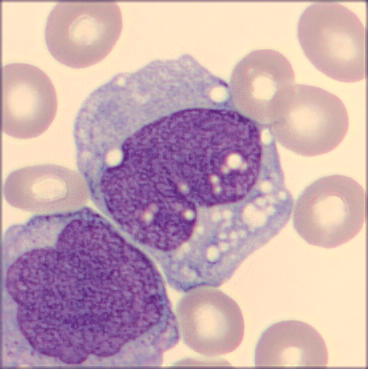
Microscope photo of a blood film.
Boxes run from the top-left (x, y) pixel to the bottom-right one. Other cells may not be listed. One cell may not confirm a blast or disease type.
(3, 196) to (160, 369): monoblast
(76, 52) to (291, 295): monoblast